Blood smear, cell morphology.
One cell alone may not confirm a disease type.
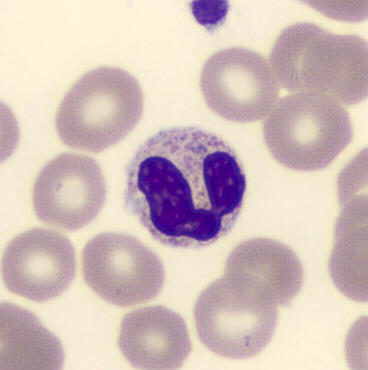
The cell is a neutrophil.